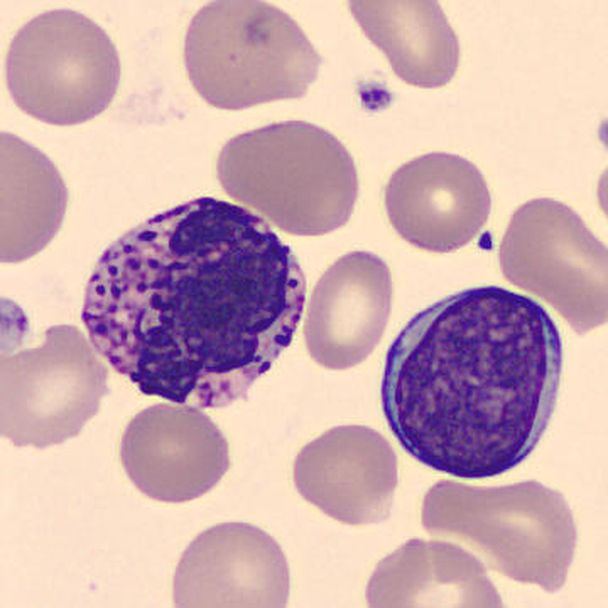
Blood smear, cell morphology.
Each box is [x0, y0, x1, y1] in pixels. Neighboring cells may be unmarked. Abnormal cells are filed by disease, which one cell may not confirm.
Basophil: [81, 192, 308, 412]
Lymphocyte: [388, 273, 568, 469]